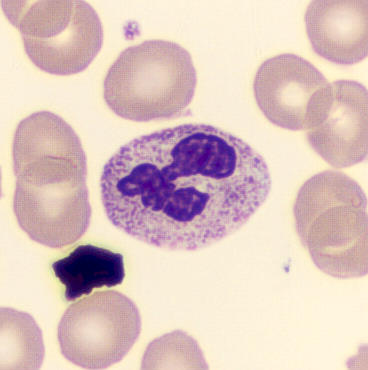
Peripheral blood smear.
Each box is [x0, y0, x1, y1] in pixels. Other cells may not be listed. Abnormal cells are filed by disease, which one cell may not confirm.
Neutrophil: [97, 119, 271, 254]